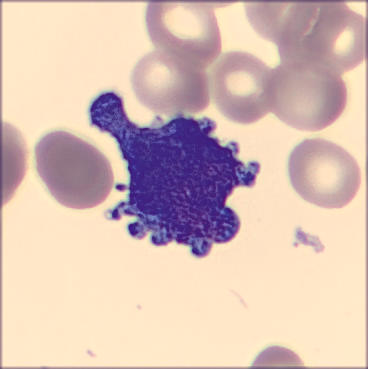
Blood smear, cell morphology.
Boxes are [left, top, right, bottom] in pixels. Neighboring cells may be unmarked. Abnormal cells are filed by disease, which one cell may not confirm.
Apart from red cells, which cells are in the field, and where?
Acute promyelocytic leukemia (AML-M3) cell: [116, 111, 246, 253]